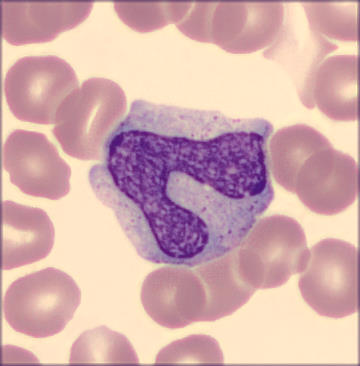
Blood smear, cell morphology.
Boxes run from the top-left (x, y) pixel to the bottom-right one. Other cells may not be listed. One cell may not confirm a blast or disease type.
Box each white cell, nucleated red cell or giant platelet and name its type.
Monocyte: (90, 99) to (275, 268)